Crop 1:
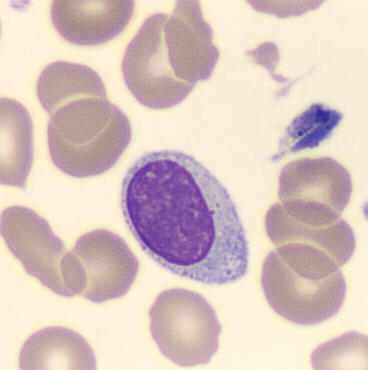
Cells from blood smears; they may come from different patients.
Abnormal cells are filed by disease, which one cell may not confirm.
Large granular lymphocyte.
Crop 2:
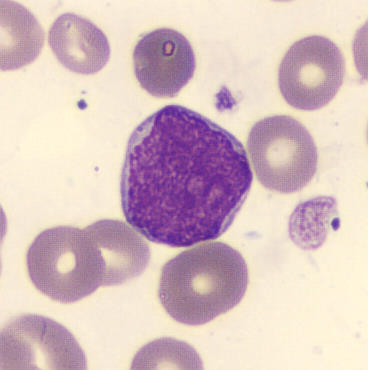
Myeloblast.